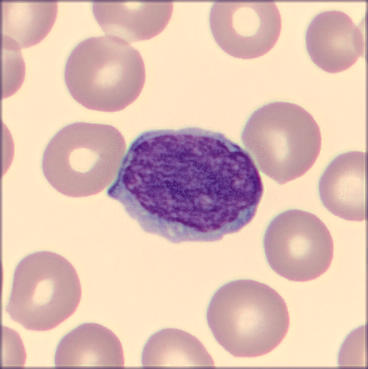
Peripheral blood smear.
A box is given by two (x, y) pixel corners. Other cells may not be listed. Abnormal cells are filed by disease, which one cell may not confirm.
Chronic lymphocytic leukemia cell: (108, 123)-(264, 245)